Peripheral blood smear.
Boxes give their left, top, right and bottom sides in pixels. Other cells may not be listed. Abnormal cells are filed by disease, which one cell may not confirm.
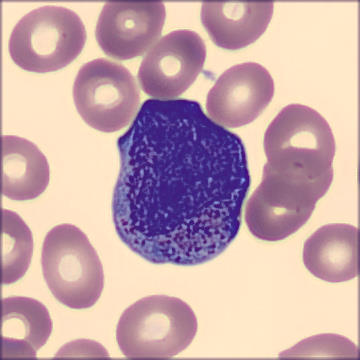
Acute promyelocytic leukemia (AML-M3) cell: left=108, top=98, right=252, bottom=268